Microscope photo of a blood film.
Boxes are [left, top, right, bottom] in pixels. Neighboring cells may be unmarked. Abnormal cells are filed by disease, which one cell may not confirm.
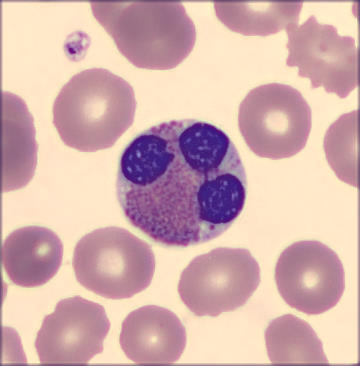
Eosinophil: [114, 116, 249, 247]